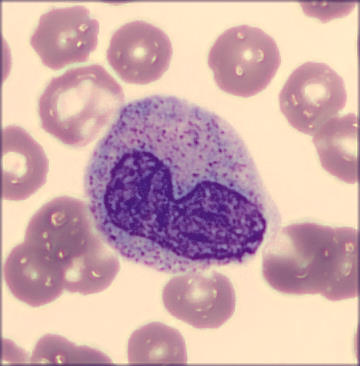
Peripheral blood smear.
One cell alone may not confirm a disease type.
Neutrophil.